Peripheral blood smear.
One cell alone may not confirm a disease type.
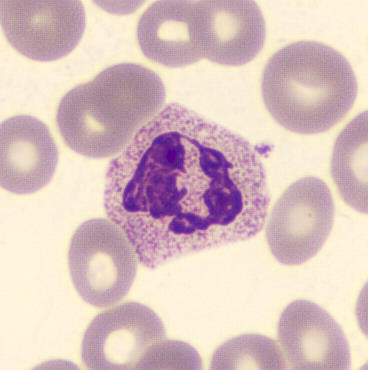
Classified as a neutrophil.